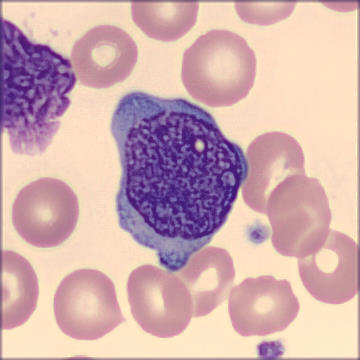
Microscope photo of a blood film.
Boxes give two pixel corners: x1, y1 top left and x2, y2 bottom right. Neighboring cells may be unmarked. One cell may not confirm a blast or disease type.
x1=110 y1=88 x2=244 y2=274: undifferentiated blast